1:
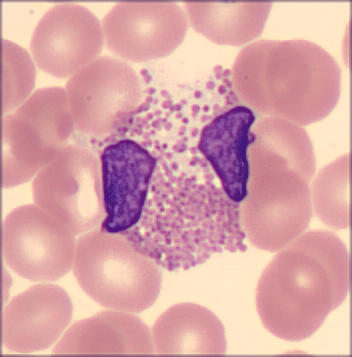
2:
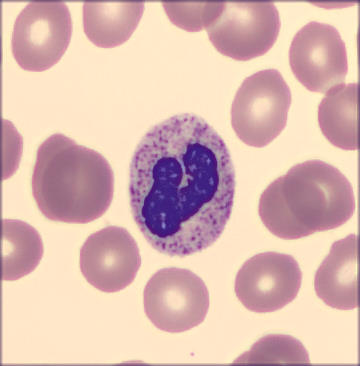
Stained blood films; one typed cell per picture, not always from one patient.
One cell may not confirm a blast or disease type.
1: eosinophil
2: neutrophil